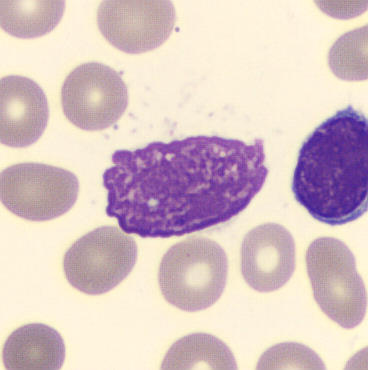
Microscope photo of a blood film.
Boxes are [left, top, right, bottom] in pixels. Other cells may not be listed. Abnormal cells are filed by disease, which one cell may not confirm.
Lysed cell: [101, 130, 271, 242]
Chronic lymphocytic leukemia cell: [288, 92, 368, 235]